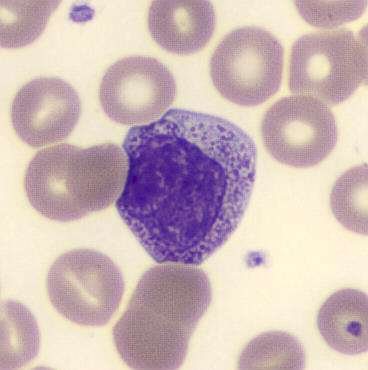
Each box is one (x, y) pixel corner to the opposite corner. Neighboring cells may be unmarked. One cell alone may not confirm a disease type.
Peripheral blood smear.
Myelocyte: (112, 107) to (259, 266)